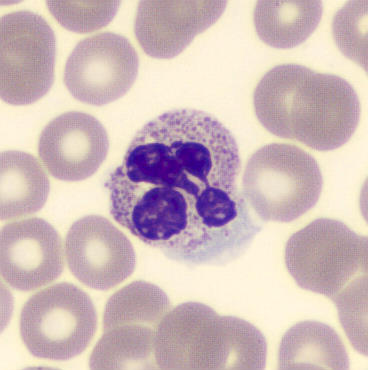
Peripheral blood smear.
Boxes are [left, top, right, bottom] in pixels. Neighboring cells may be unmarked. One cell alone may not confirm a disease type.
[104, 105, 258, 268]: neutrophil